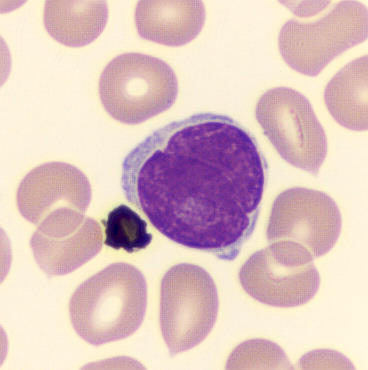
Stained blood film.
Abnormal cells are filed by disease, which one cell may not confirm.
Sézary cell.